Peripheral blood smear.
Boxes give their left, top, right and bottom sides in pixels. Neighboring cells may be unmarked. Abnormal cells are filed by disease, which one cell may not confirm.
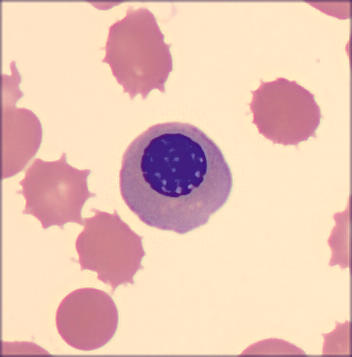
Erythroblast: left=121, top=118, right=232, bottom=233